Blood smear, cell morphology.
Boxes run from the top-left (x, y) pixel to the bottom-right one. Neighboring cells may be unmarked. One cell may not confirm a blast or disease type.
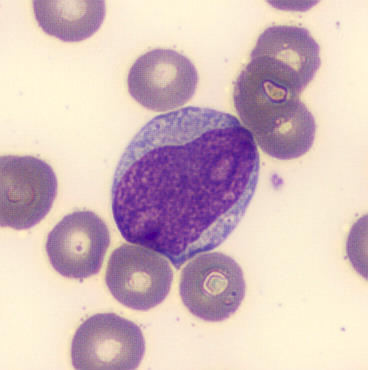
Monoblast: (108, 106) to (263, 267)